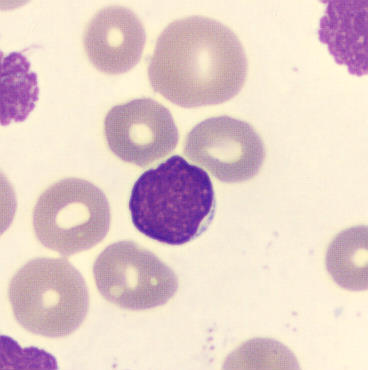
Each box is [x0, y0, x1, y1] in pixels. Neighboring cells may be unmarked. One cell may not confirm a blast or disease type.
Peripheral blood smear.
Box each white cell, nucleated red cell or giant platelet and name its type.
Follicular lymphoma cell: [127, 154, 217, 245]